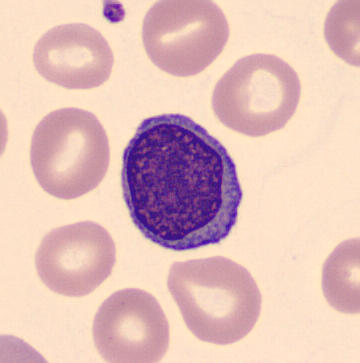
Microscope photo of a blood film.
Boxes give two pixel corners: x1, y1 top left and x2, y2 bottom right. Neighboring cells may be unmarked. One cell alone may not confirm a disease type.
x1=119 y1=113 x2=243 y2=254: marginal zone lymphoma cell